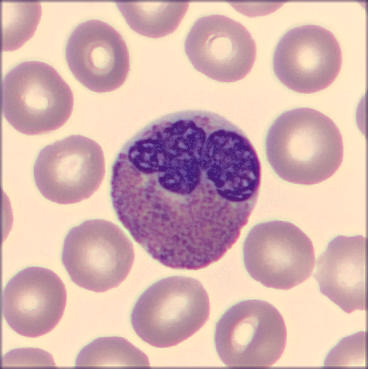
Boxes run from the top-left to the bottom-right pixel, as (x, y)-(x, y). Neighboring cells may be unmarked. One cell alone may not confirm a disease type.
Peripheral blood smear.
(107, 108)-(262, 270): eosinophil